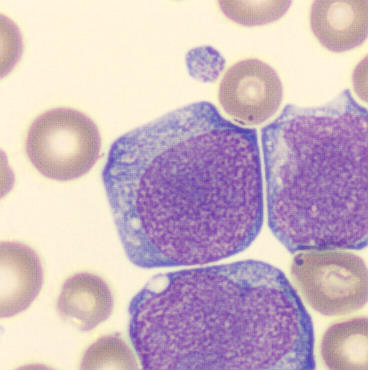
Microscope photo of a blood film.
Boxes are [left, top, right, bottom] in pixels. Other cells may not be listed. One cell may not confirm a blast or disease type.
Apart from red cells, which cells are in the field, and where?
3 cells are marked: monoblast (3).
Monoblast: [100, 101, 265, 273]
Monoblast: [115, 275, 311, 370]
Monoblast: [260, 75, 357, 247]